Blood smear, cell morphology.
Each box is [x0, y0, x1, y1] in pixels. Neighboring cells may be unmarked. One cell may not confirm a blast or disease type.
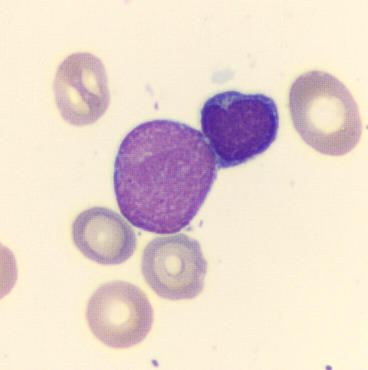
Lymphoblast: [111, 117, 219, 235]